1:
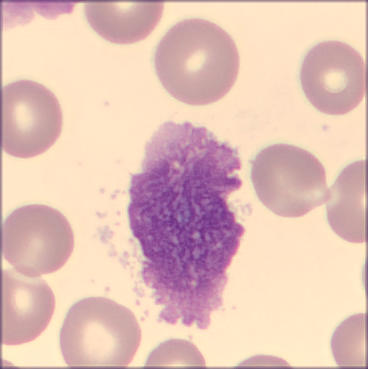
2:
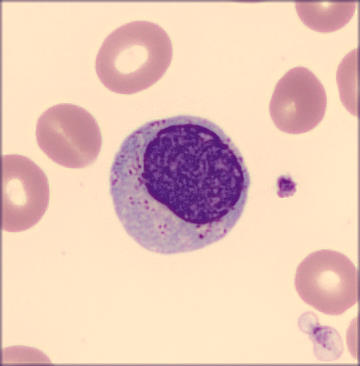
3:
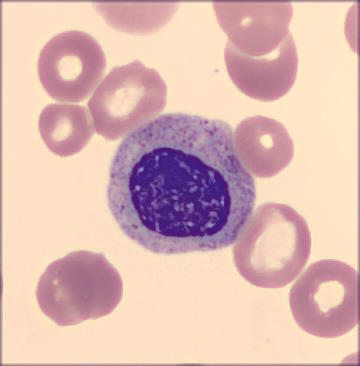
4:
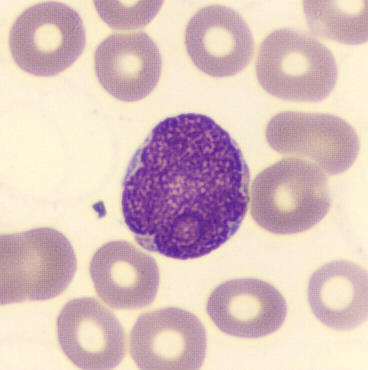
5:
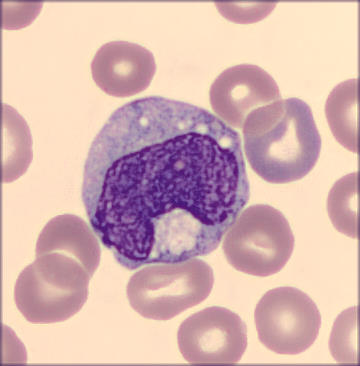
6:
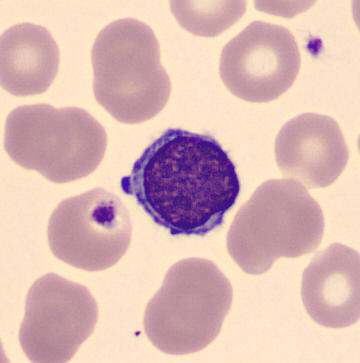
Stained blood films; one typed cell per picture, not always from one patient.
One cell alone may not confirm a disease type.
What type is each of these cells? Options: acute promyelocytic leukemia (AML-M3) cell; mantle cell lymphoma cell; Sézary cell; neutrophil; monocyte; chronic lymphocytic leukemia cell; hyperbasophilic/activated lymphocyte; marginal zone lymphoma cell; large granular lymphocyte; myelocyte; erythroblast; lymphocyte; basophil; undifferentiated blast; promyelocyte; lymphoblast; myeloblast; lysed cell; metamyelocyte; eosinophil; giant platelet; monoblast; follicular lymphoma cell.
1: lysed cell
2: large granular lymphocyte
3: myelocyte
4: monoblast
5: monocyte
6: marginal zone lymphoma cell